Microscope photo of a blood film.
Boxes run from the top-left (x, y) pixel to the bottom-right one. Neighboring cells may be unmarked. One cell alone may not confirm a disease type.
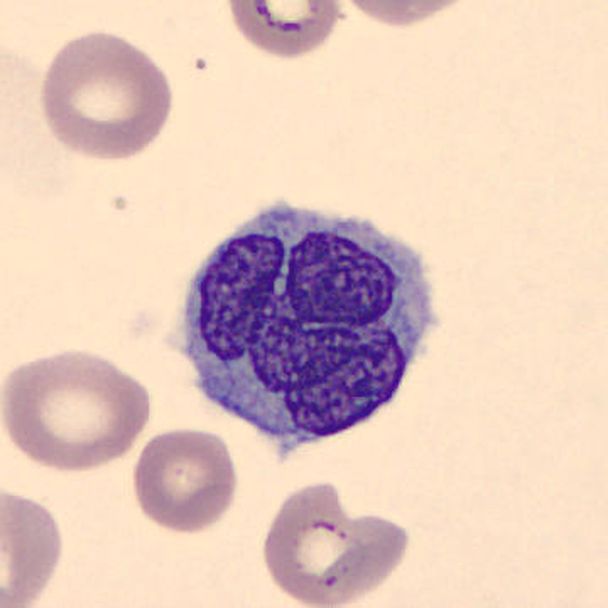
(178, 198) to (438, 451): monocyte